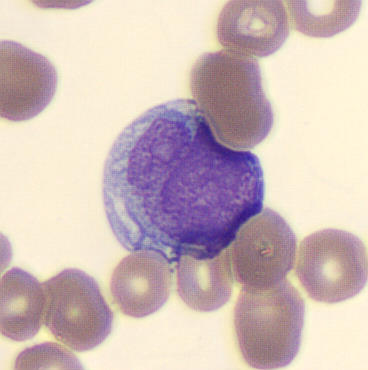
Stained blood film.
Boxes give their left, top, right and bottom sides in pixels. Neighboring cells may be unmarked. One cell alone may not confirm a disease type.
Myeloblast: left=98, top=96, right=268, bottom=263